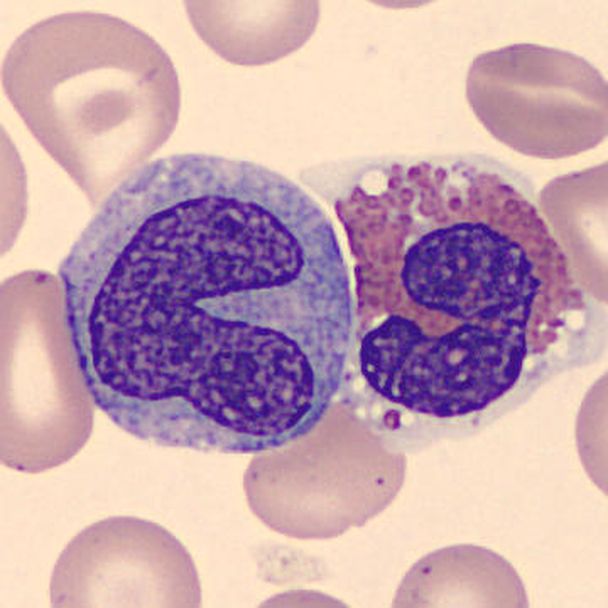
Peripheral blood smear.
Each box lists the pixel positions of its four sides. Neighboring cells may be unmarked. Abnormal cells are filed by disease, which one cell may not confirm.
Monocyte: left=62, top=150, right=354, bottom=453